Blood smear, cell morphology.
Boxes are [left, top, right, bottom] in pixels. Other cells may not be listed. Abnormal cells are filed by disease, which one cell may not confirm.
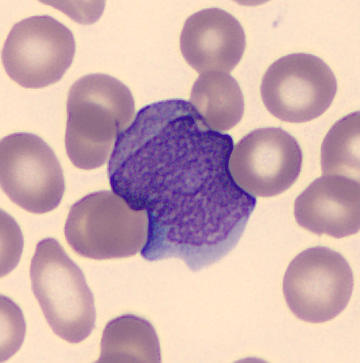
Acute promyelocytic leukemia (AML-M3) cell: [105, 98, 256, 270]